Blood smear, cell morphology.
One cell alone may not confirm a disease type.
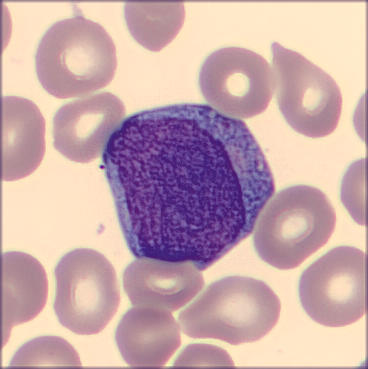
Classified as a myeloblast.